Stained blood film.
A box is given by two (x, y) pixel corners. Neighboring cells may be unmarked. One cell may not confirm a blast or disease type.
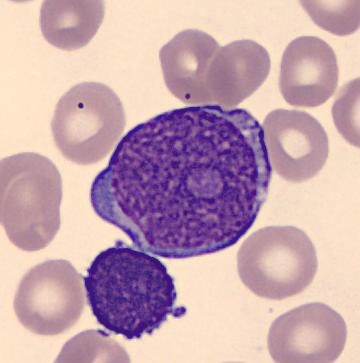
Lymphoblast: (88, 103)-(274, 260)